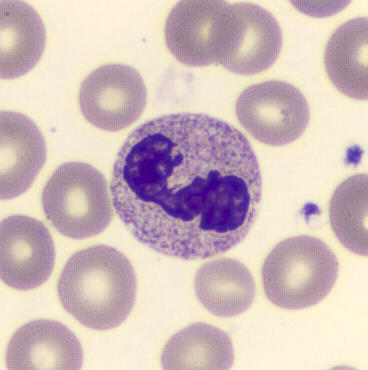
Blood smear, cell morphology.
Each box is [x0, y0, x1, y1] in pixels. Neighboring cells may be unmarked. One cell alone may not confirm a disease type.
[108, 110, 265, 262]: neutrophil